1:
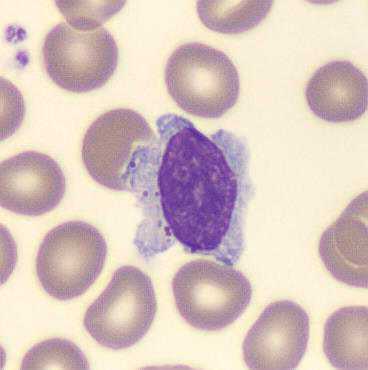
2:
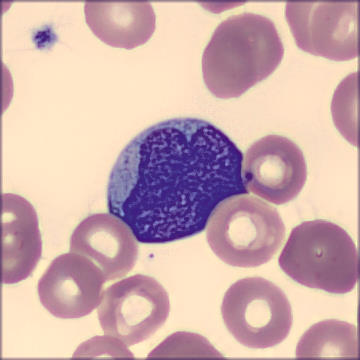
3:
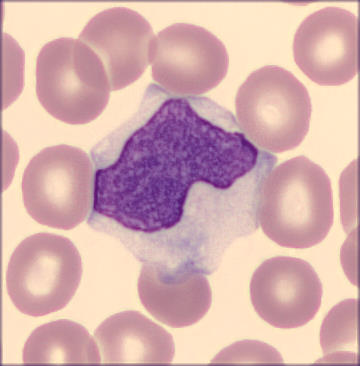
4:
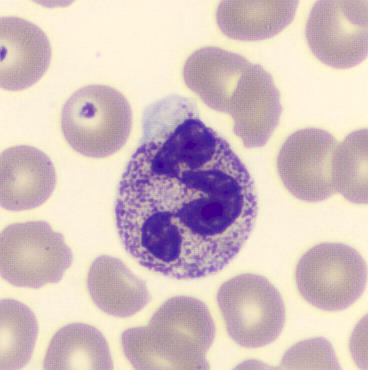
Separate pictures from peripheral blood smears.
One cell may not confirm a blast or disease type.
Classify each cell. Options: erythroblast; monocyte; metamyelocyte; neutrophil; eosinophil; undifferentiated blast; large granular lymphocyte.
1: large granular lymphocyte
2: undifferentiated blast
3: monocyte
4: neutrophil